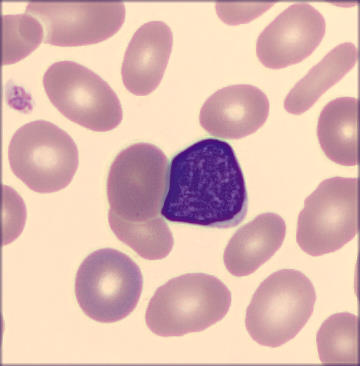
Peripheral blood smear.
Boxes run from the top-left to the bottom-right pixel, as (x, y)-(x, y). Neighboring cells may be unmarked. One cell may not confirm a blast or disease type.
Lymphoblast: (160, 137)-(249, 228)